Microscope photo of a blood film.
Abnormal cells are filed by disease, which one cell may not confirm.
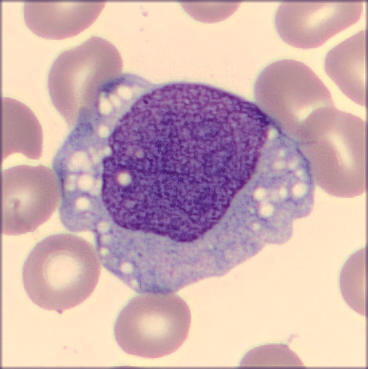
Monoblast.